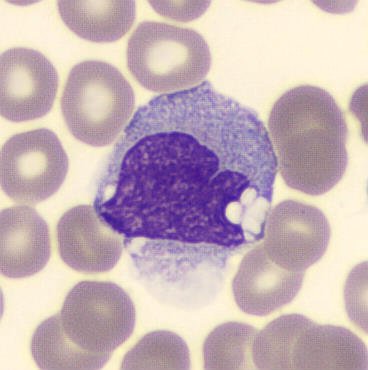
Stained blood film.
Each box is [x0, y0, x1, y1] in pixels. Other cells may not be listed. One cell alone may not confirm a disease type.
Monocyte: [89, 75, 279, 311]